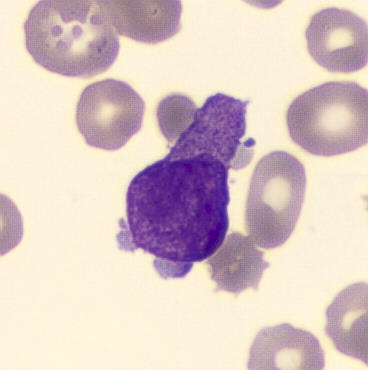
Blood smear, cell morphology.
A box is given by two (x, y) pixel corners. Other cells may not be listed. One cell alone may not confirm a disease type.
Acute promyelocytic leukemia (AML-M3) cell: (117, 96)-(254, 284)